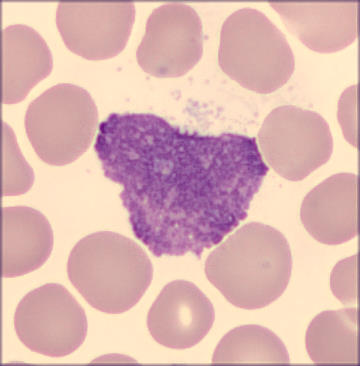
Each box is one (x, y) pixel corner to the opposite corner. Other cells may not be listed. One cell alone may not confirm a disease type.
Peripheral blood smear.
Lysed cell: (92, 110) to (264, 260)